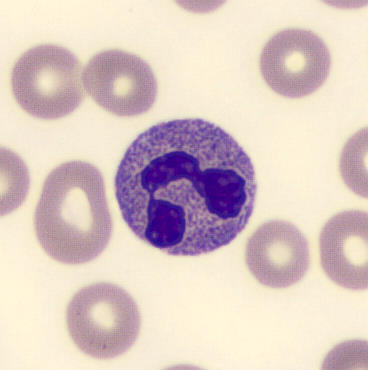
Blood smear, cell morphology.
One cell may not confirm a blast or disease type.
Neutrophil.